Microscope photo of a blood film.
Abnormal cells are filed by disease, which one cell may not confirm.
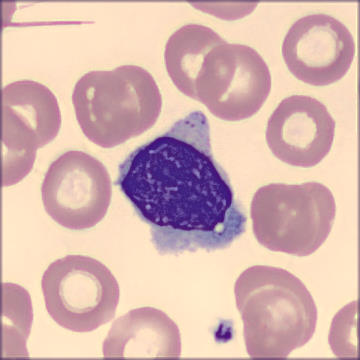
Classified as a large granular lymphocyte.